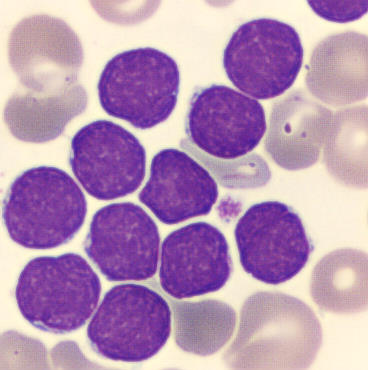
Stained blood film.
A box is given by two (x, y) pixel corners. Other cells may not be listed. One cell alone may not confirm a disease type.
8 cells are marked: follicular lymphoma cell (8).
Follicular lymphoma cell: (1, 164)-(86, 250)
Follicular lymphoma cell: (1, 248)-(103, 330)
Follicular lymphoma cell: (84, 281)-(166, 354)
Follicular lymphoma cell: (94, 32)-(186, 124)
Follicular lymphoma cell: (164, 204)-(232, 301)
Follicular lymphoma cell: (183, 82)-(264, 156)
Follicular lymphoma cell: (205, 13)-(314, 95)
Follicular lymphoma cell: (239, 194)-(309, 284)